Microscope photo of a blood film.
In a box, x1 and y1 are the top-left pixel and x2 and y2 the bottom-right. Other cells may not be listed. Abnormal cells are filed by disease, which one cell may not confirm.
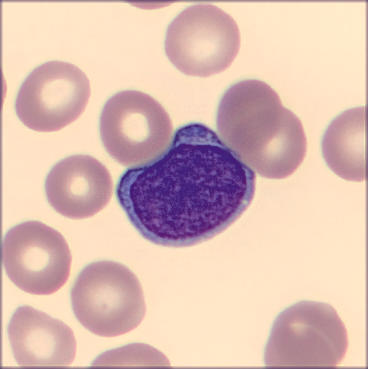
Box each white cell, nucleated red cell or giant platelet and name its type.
Undifferentiated blast: x1=116 y1=103 x2=256 y2=232